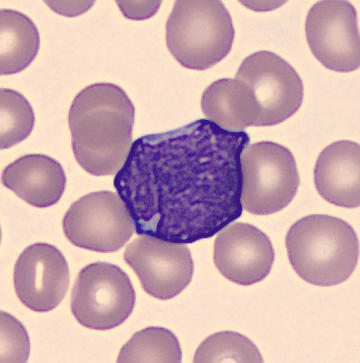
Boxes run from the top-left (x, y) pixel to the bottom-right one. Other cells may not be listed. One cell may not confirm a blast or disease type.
Microscope photo of a blood film.
Lymphoblast: (113, 116) to (251, 245)